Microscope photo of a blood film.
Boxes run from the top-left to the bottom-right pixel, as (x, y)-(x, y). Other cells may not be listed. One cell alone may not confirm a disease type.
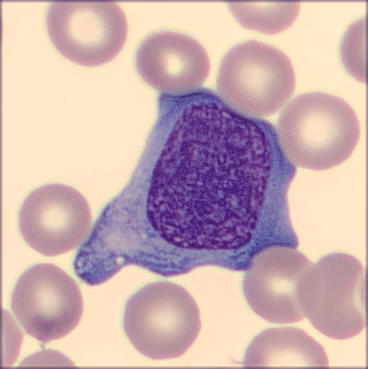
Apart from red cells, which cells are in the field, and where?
Hyperbasophilic/activated lymphocyte: (80, 85)-(296, 278)